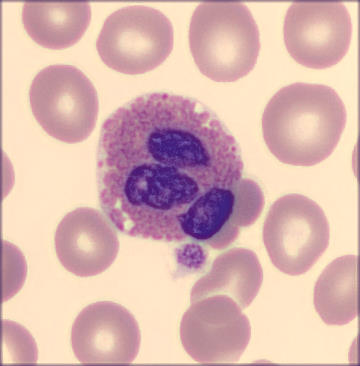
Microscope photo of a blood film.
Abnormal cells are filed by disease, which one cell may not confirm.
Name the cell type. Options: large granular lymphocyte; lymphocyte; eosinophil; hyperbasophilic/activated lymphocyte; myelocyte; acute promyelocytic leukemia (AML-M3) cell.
This is an eosinophil.